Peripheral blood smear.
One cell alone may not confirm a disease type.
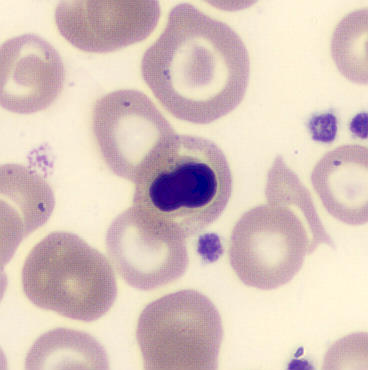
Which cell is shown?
Erythroblast.